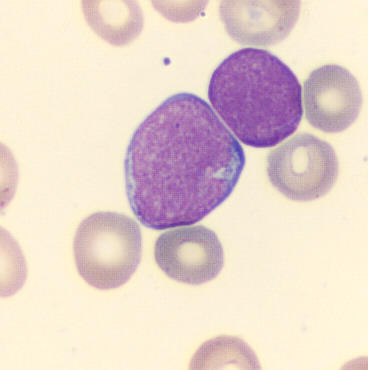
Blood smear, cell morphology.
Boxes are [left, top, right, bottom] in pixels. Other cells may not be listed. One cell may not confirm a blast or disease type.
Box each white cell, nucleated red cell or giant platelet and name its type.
Lymphoblast: [122, 89, 246, 231]
Lymphoblast: [205, 45, 303, 148]